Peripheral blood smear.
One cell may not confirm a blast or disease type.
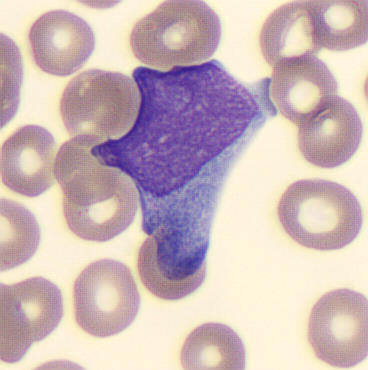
This is a myeloblast.